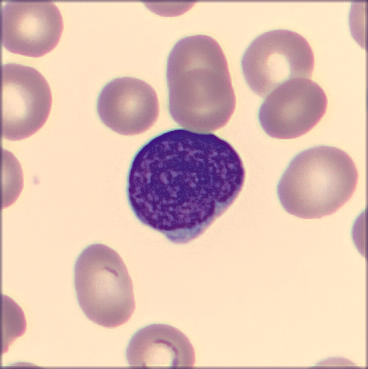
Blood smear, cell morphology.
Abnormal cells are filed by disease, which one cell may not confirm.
Cell type: lymphoblast.